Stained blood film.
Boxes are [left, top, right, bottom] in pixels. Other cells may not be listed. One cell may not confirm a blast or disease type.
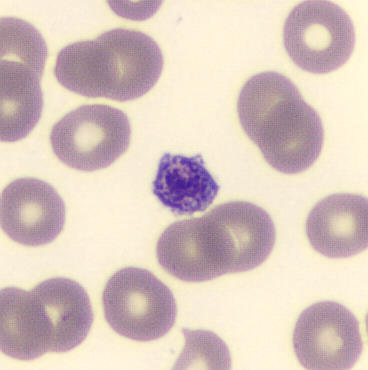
Giant platelet: [146, 140, 228, 227]